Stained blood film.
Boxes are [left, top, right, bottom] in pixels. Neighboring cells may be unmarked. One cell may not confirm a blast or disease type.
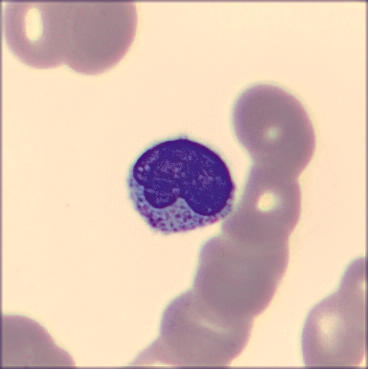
[126, 133, 234, 236]: large granular lymphocyte